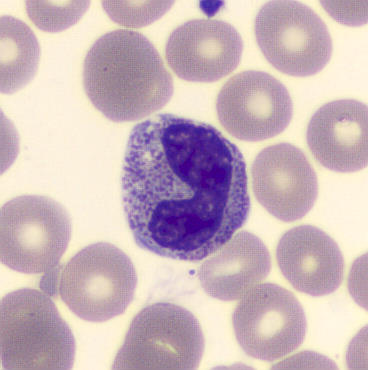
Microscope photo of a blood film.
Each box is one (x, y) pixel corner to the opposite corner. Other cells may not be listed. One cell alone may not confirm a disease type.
(116, 111) to (253, 262): metamyelocyte